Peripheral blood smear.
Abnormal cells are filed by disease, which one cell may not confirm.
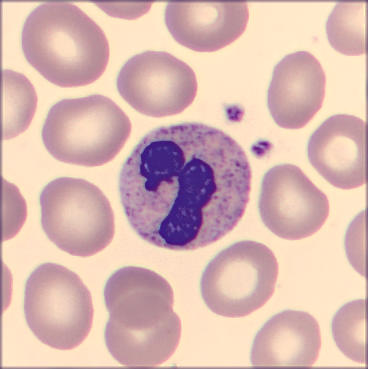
The cell is a neutrophil.